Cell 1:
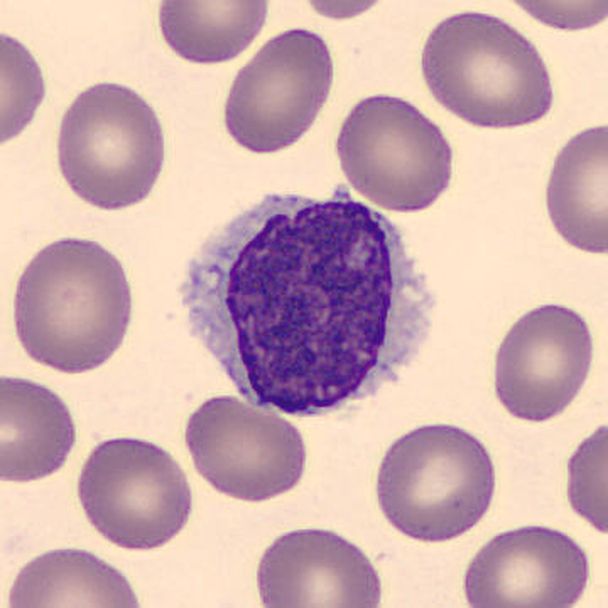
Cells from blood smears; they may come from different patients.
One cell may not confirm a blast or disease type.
Marginal zone lymphoma cell.
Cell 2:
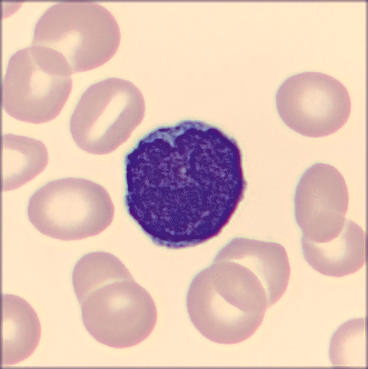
Sézary cell.
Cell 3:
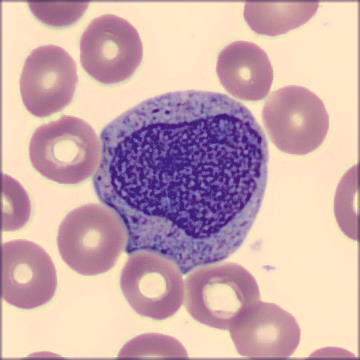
Acute promyelocytic leukemia (AML-M3) cell.